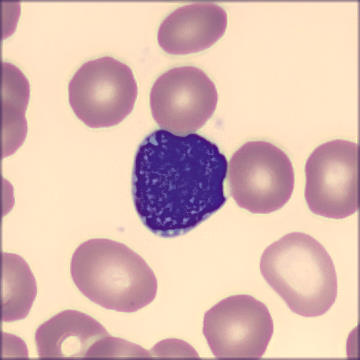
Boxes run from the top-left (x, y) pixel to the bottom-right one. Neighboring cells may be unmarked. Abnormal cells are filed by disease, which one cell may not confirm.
Stained blood film.
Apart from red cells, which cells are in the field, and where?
Lymphoblast: (129, 127) to (228, 237)